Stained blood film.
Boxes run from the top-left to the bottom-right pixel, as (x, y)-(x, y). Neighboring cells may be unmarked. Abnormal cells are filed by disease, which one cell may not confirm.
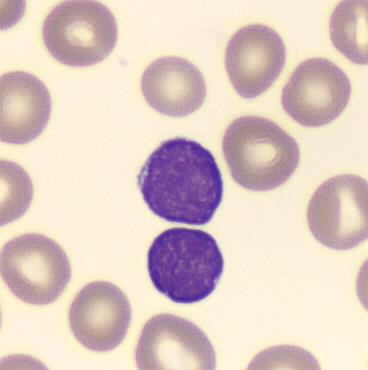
Follicular lymphoma cell: (134, 135)-(224, 225)
Follicular lymphoma cell: (144, 226)-(224, 304)